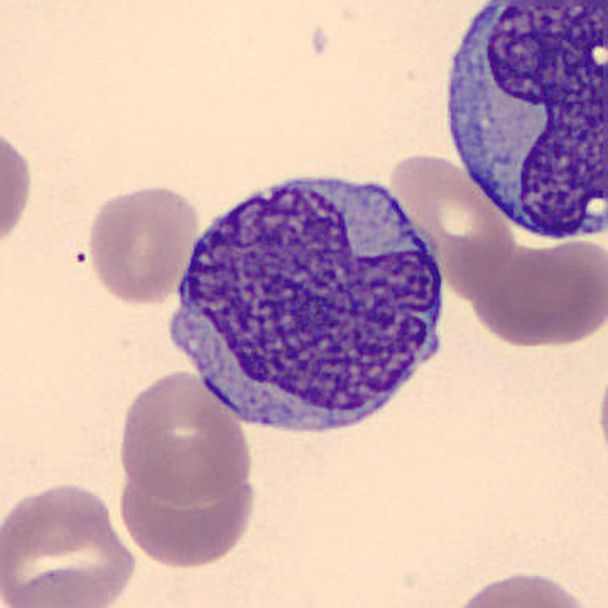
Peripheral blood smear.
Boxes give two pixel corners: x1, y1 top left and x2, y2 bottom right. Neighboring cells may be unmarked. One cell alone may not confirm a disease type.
Monoblast: x1=172 y1=171 x2=446 y2=433